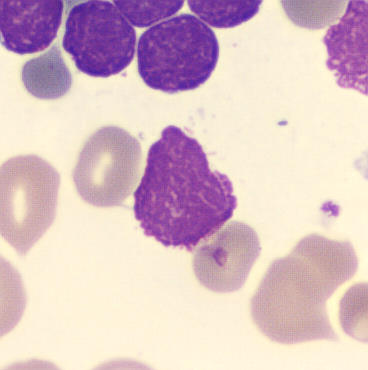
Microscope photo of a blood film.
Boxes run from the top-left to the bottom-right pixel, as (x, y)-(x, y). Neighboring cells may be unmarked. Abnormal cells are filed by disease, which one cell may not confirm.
Lysed cell: (67, 0)-(128, 84)
Chronic lymphocytic leukemia cell: (127, 0)-(204, 92)
Lysed cell: (131, 121)-(238, 252)
3 cells are marked: lysed cell (2) and chronic lymphocytic leukemia cell (1).